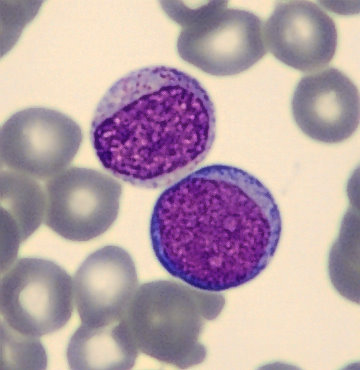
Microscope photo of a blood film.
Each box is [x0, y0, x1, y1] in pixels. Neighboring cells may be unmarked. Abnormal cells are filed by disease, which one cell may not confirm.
[88, 60, 219, 187]: lymphocyte
[145, 162, 283, 293]: undifferentiated blast